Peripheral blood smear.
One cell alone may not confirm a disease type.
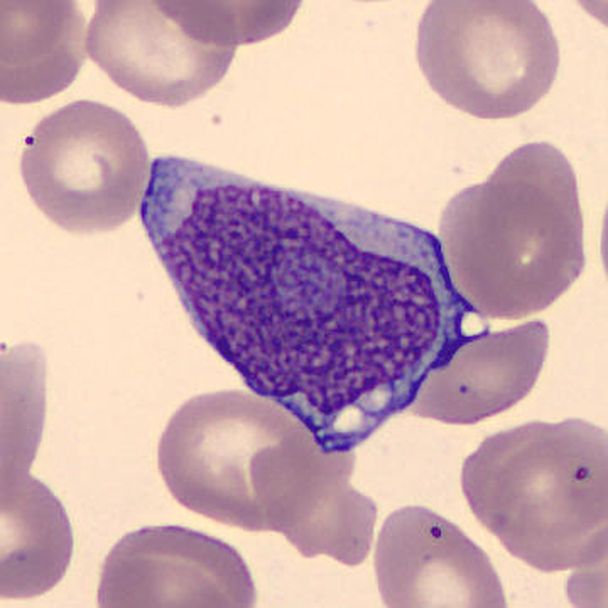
Cell type: myeloblast.